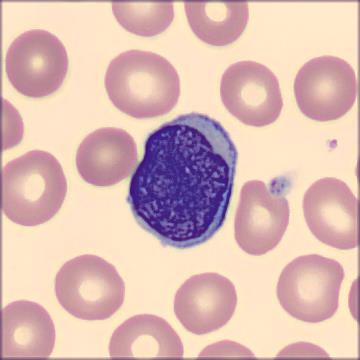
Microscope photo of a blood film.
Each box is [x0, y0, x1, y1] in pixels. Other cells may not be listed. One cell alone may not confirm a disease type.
Sézary cell: [126, 112, 240, 252]